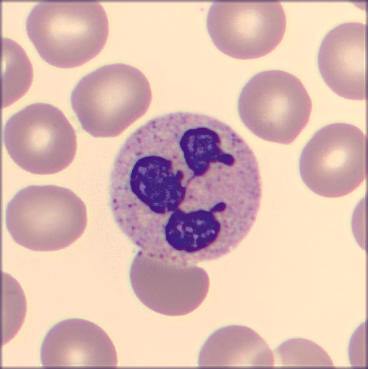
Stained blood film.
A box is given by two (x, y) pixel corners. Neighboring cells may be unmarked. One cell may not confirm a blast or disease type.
Neutrophil: (107, 109)-(262, 265)